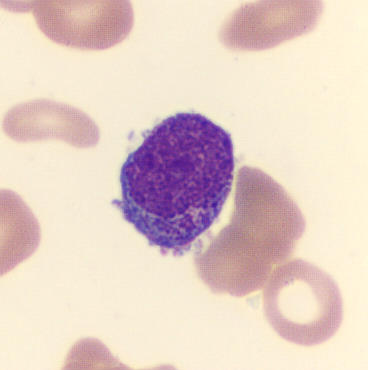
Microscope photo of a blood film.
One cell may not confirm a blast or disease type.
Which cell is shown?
Acute promyelocytic leukemia (AML-M3) cell.